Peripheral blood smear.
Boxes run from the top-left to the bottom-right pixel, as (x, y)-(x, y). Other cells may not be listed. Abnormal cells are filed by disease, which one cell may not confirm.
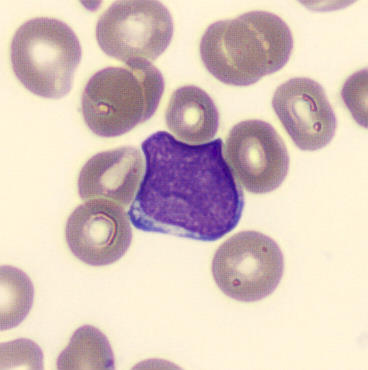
(127, 127)-(246, 244): undifferentiated blast